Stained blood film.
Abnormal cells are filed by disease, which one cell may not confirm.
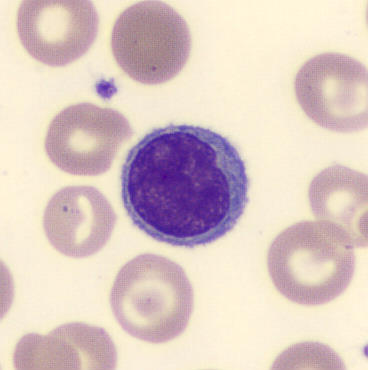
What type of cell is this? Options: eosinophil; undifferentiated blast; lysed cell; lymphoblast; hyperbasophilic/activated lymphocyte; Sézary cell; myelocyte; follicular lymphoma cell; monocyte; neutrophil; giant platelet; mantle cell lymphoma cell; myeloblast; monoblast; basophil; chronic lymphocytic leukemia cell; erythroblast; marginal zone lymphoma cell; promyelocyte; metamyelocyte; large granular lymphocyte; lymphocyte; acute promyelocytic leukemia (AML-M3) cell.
The cell is a lymphocyte.